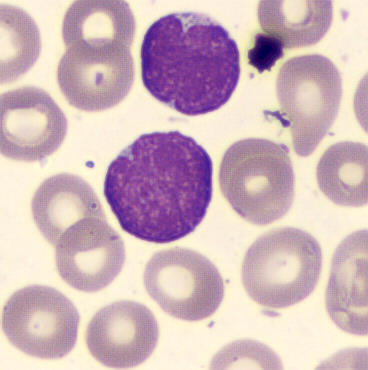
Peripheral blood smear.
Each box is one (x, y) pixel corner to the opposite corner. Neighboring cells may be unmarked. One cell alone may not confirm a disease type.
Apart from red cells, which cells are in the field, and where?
Mantle cell lymphoma cell: (103, 127) to (216, 245)
Mantle cell lymphoma cell: (139, 7) to (240, 117)